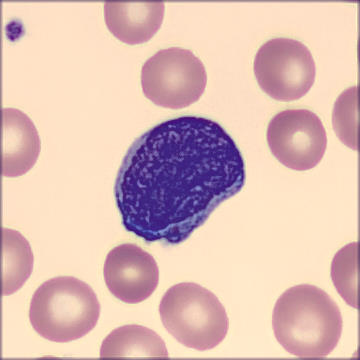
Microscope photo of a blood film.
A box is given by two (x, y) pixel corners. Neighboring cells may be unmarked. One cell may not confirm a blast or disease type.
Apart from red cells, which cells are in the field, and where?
Acute promyelocytic leukemia (AML-M3) cell: (114, 112)-(246, 246)